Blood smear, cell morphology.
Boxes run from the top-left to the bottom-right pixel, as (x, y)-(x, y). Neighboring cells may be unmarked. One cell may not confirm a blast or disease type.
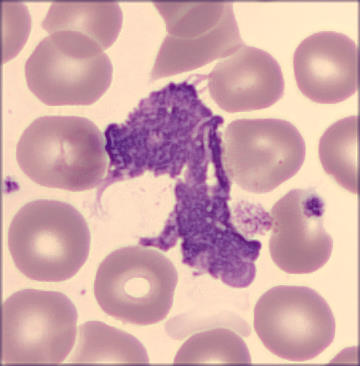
(99, 75)-(230, 227): lysed cell